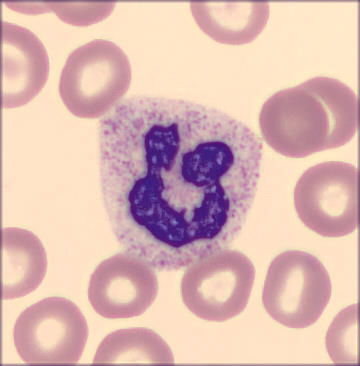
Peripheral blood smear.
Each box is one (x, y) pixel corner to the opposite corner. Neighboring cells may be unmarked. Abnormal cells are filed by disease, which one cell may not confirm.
Neutrophil: (95, 92) to (261, 273)